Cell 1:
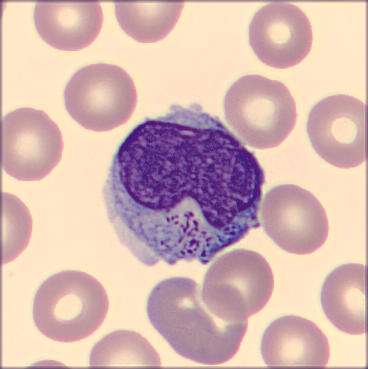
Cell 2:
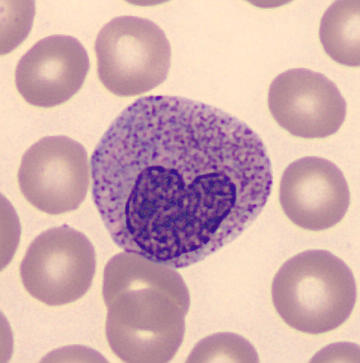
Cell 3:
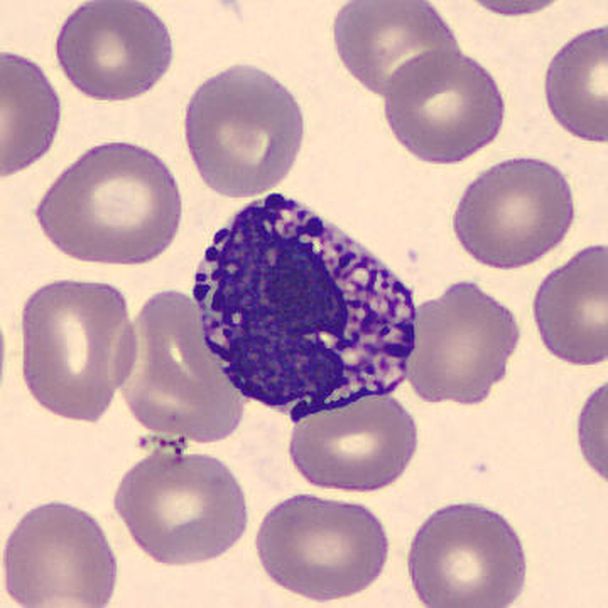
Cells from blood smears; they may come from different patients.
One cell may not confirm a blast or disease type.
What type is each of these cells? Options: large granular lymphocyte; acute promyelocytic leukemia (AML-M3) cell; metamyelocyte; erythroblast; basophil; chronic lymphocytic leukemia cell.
Cell 1: large granular lymphocyte
Cell 2: metamyelocyte
Cell 3: basophil